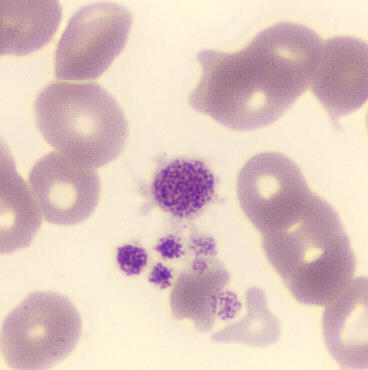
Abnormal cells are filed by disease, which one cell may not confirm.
Stained blood film.
Giant platelet.